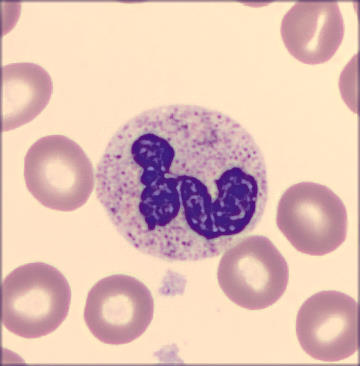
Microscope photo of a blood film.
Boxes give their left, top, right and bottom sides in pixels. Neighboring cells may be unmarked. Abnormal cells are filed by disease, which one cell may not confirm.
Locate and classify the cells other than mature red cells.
Neutrophil: left=94, top=100, right=270, bottom=262